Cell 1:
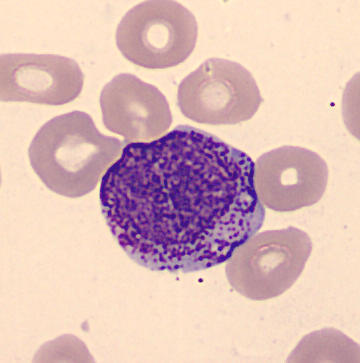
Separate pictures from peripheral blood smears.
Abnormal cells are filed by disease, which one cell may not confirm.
Large granular lymphocyte.
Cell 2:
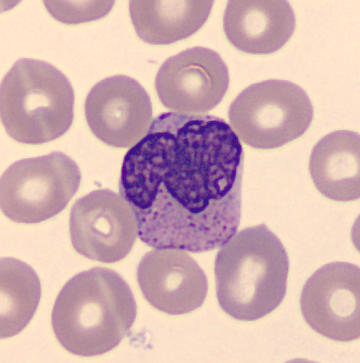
Metamyelocyte.